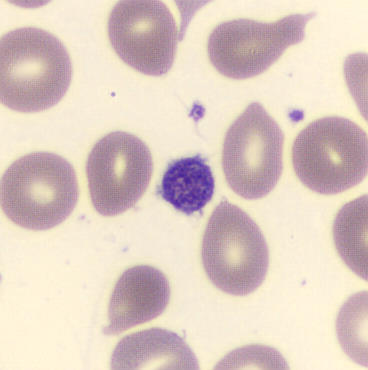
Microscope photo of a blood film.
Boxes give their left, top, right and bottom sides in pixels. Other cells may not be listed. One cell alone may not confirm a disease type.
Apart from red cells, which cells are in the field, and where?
Giant platelet: left=157, top=155, right=216, bottom=215